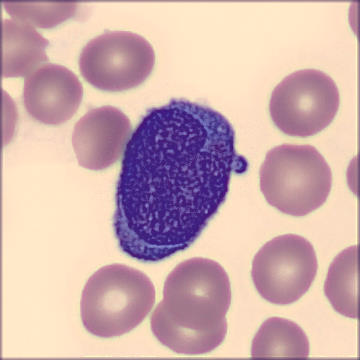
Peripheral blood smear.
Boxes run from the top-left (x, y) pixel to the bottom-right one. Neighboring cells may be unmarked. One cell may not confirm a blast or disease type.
Acute promyelocytic leukemia (AML-M3) cell: (110, 97) to (236, 262)